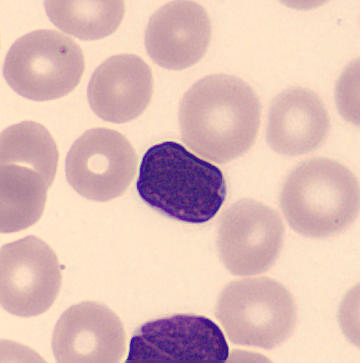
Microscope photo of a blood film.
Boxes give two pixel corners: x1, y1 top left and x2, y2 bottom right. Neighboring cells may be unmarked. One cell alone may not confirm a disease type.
Follicular lymphoma cell: x1=133 y1=139 x2=228 y2=224